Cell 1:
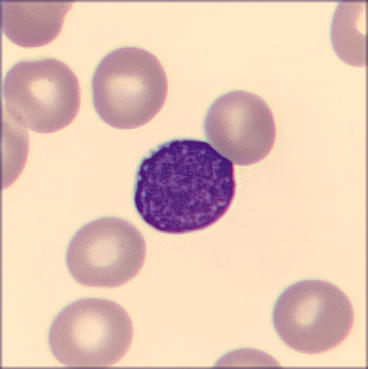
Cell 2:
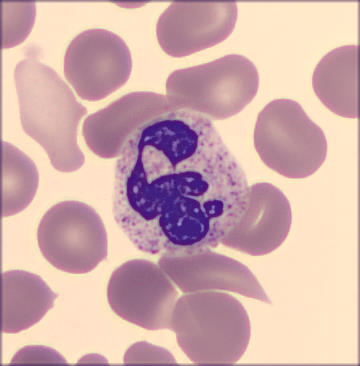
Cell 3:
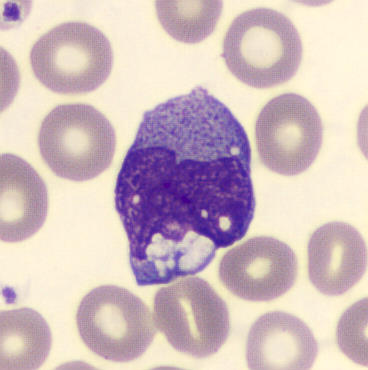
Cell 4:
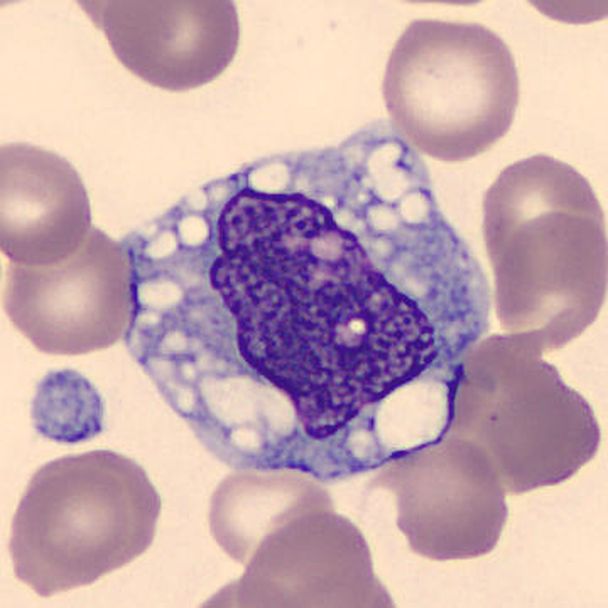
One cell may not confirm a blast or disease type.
Separate pictures from peripheral blood smears.
Cell 1: lymphoblast
Cell 2: neutrophil
Cell 3: monocyte
Cell 4: monocyte